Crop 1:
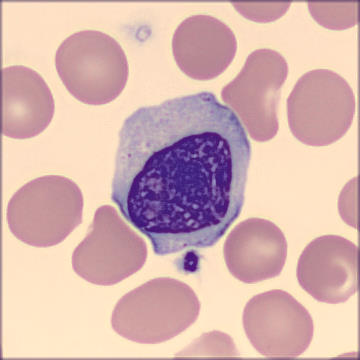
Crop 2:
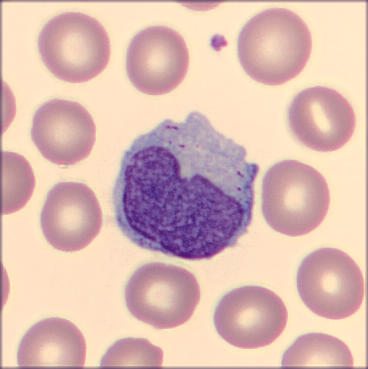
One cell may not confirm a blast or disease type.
Stained blood films; one typed cell per picture, not always from one patient.
Crop 1: large granular lymphocyte
Crop 2: monocyte